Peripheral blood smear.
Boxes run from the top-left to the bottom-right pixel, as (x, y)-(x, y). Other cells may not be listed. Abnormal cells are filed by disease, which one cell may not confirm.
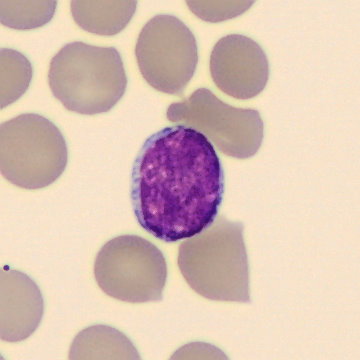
Chronic lymphocytic leukemia cell: (127, 122)-(227, 243)